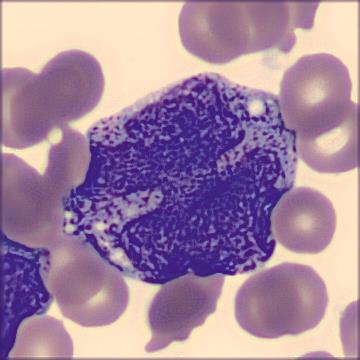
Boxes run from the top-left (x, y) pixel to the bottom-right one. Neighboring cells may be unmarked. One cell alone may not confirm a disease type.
Peripheral blood smear.
(72, 69) to (296, 284): acute promyelocytic leukemia (AML-M3) cell